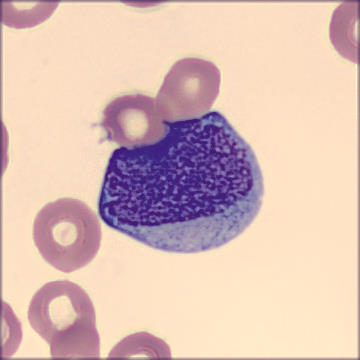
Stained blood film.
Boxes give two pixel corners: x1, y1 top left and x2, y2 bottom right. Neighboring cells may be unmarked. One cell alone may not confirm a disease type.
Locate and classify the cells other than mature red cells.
Undifferentiated blast: x1=94 y1=109 x2=267 y2=256